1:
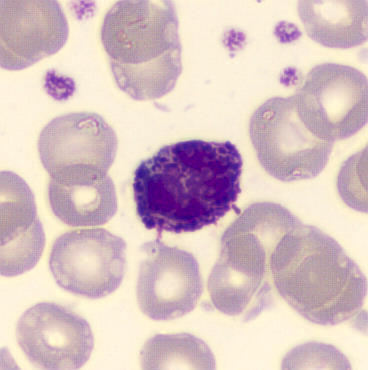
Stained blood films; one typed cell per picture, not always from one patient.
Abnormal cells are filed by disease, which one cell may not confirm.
Basophil.
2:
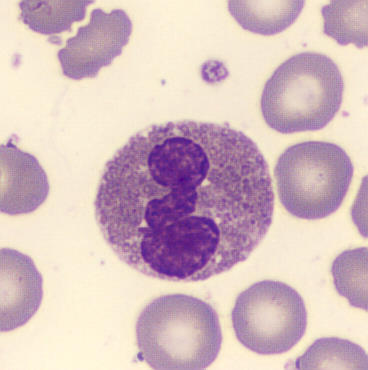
Eosinophil.
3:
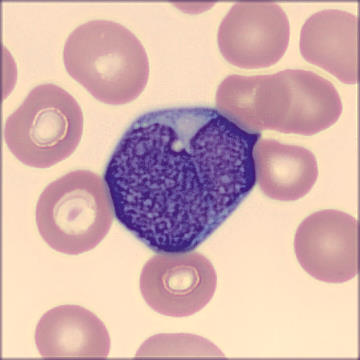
Undifferentiated blast.
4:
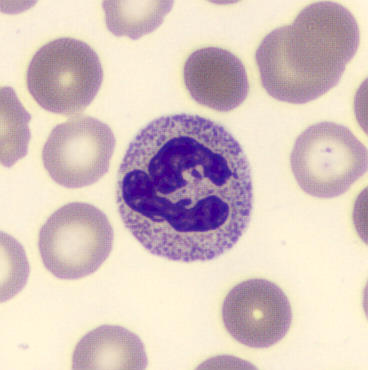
Neutrophil.
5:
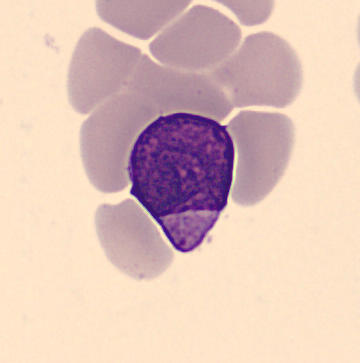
Lymphocyte.
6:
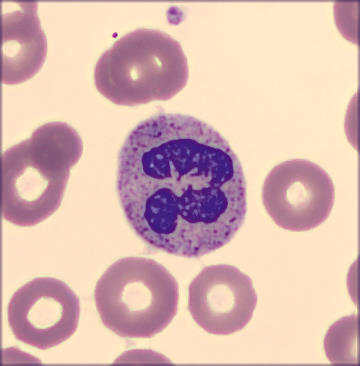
Neutrophil.
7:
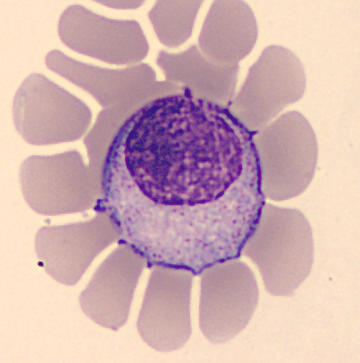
Myelocyte.
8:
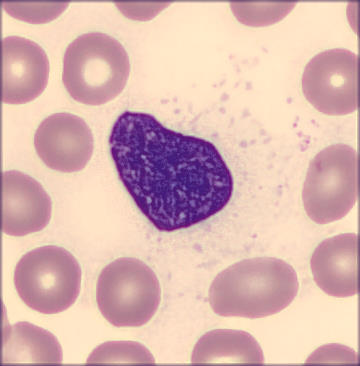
Lysed cell.